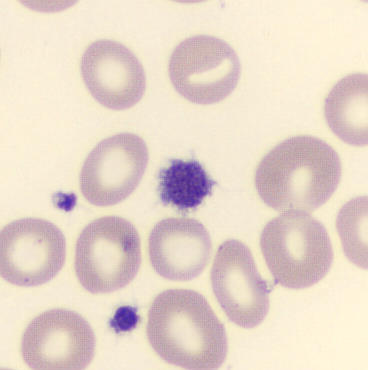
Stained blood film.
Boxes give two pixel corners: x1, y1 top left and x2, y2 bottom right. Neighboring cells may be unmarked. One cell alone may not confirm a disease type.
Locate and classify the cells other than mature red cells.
Giant platelet: x1=151 y1=157 x2=204 y2=205